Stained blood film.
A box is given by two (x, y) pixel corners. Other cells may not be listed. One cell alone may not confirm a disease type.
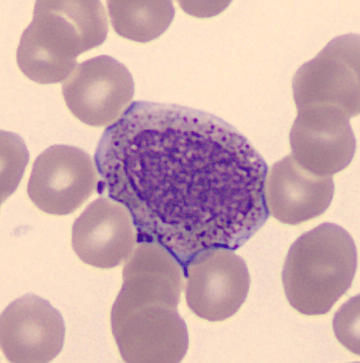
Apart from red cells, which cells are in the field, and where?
Myelocyte: (93, 98)-(271, 273)